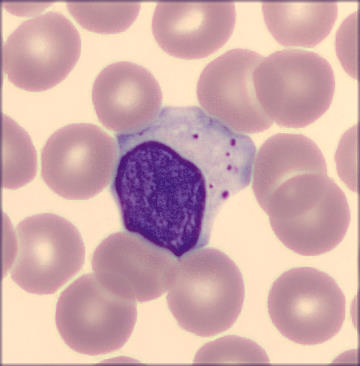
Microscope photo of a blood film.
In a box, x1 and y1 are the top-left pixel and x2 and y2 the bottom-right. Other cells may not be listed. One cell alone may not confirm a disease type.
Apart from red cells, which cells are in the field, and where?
Large granular lymphocyte: x1=111 y1=106 x2=252 y2=257